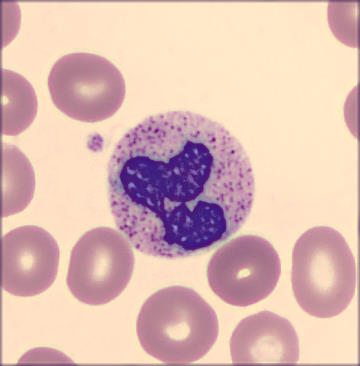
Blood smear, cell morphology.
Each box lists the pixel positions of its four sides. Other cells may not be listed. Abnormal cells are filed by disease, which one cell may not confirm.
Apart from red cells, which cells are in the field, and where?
Neutrophil: left=105, top=109, right=254, bottom=261